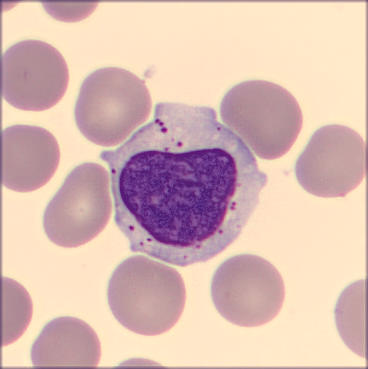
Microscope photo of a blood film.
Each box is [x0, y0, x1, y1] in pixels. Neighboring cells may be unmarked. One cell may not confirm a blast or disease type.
[105, 104, 263, 267]: large granular lymphocyte